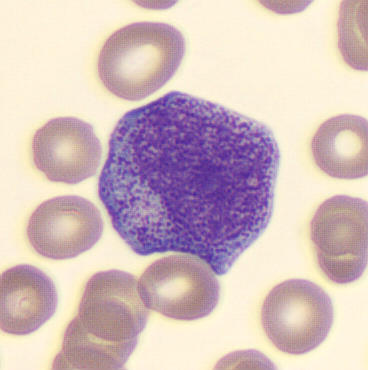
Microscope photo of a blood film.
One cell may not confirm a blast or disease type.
This is a promyelocyte.